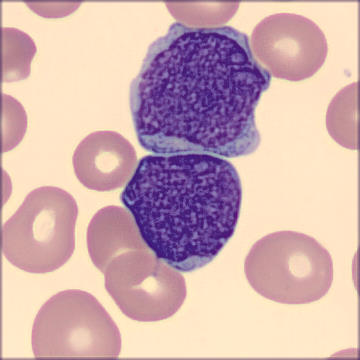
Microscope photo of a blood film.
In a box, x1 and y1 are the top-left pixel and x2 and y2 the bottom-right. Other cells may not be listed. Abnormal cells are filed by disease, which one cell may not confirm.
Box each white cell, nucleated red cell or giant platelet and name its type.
Undifferentiated blast: x1=122 y1=151 x2=245 y2=272
Undifferentiated blast: x1=128 y1=22 x2=271 y2=161